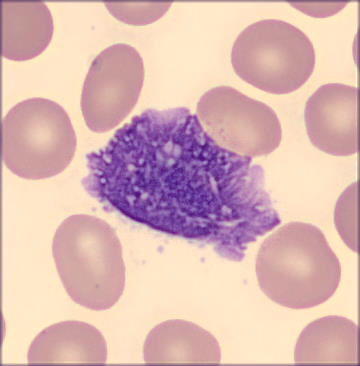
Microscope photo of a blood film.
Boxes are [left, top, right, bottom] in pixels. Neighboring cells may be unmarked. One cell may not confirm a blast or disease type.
Lysed cell: [81, 103, 274, 261]